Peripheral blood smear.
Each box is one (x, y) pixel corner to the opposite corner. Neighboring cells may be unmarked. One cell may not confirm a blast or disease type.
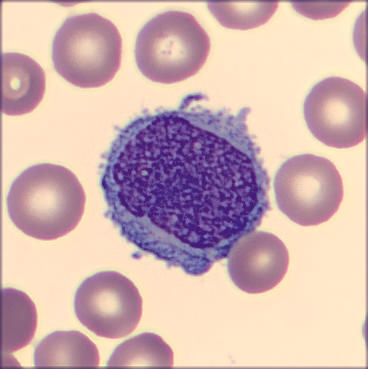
Lymphoblast: (96, 97) to (271, 277)